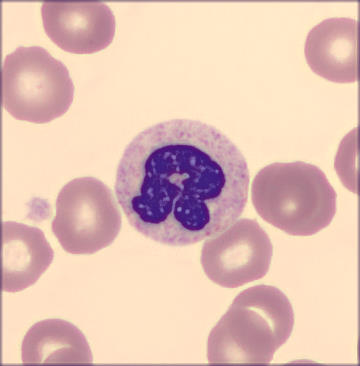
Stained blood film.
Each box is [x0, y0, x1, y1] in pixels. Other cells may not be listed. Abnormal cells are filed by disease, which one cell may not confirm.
[114, 116, 250, 248]: neutrophil